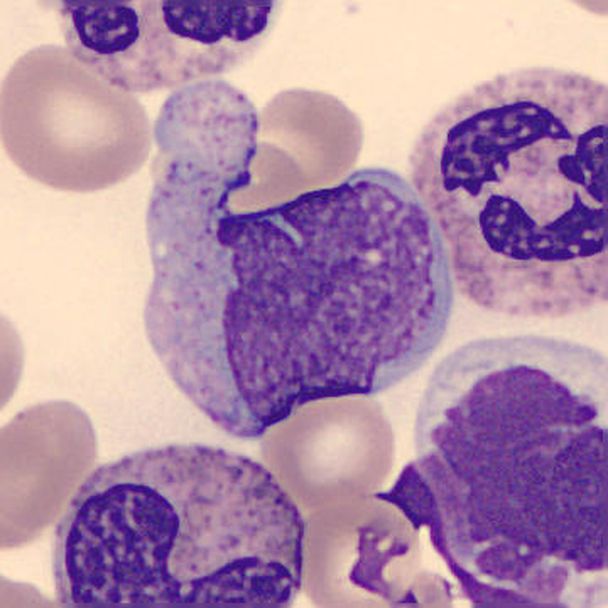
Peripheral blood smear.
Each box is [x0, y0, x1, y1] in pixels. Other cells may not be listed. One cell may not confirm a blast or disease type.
Monocyte: [143, 76, 447, 373]
Monocyte: [410, 318, 602, 608]